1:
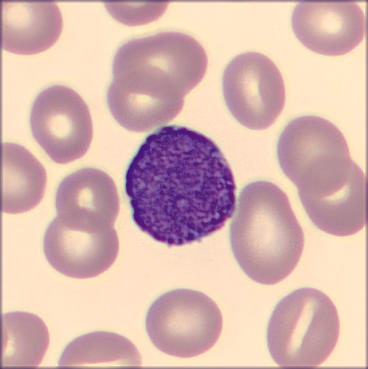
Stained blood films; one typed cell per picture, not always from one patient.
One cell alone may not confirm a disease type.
Lymphoblast.
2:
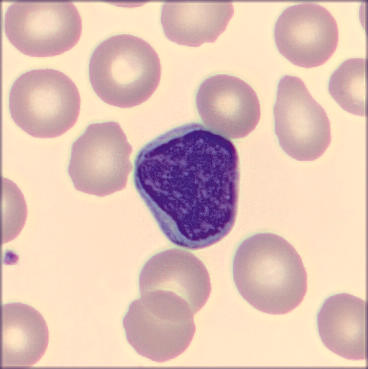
Chronic lymphocytic leukemia cell.
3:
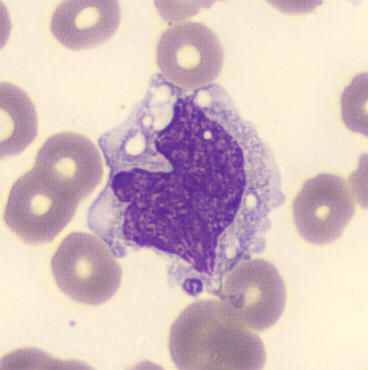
Monocyte.